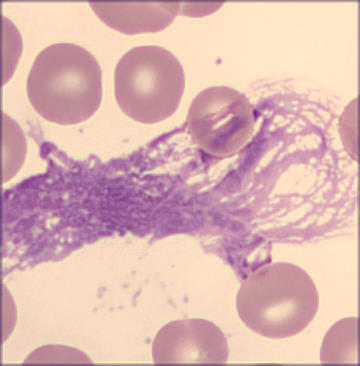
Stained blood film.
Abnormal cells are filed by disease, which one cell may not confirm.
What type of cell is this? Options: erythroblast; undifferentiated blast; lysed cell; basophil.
Lysed cell.